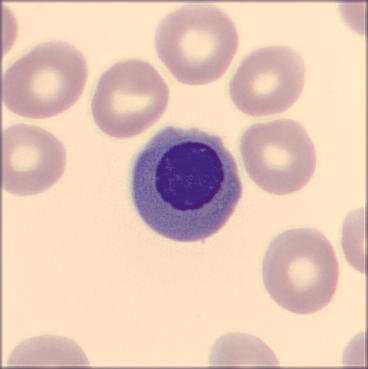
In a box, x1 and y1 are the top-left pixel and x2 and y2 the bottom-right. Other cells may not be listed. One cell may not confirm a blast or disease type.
Microscope photo of a blood film.
Erythroblast: x1=129 y1=123 x2=241 y2=241